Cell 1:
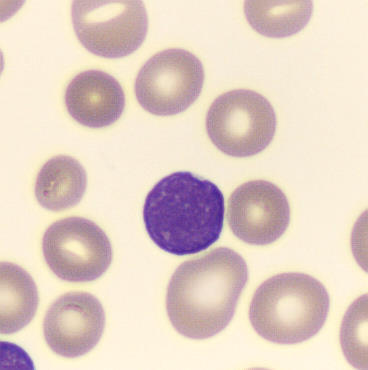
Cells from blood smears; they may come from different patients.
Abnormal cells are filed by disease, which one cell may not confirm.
Follicular lymphoma cell.
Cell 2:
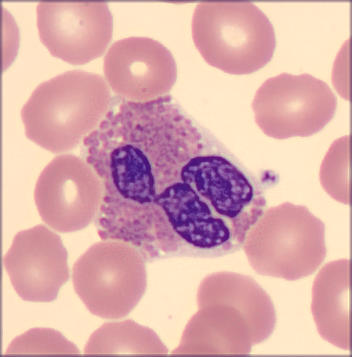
Eosinophil.
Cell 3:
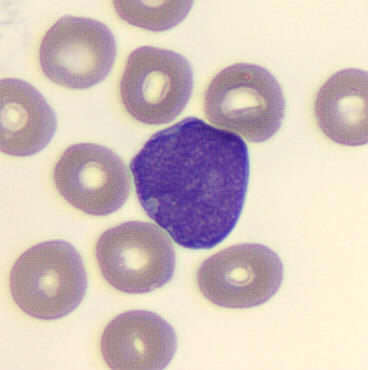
Undifferentiated blast.